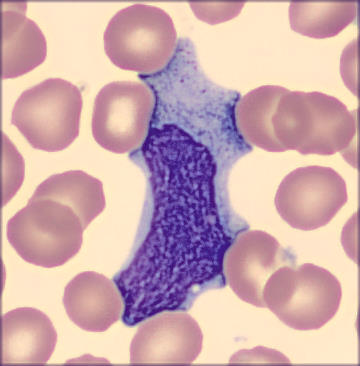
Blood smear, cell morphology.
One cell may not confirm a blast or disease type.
The cell is a marginal zone lymphoma cell.